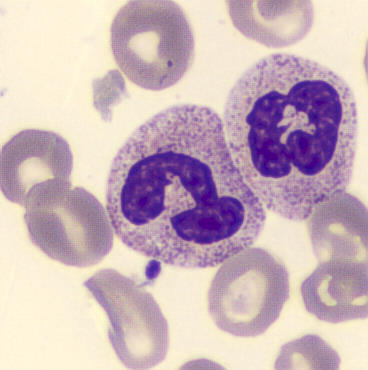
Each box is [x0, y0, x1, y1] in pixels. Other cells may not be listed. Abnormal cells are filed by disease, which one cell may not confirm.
Microscope photo of a blood film.
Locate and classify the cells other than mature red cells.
Neutrophil: [102, 103, 265, 271]
Neutrophil: [219, 51, 359, 222]